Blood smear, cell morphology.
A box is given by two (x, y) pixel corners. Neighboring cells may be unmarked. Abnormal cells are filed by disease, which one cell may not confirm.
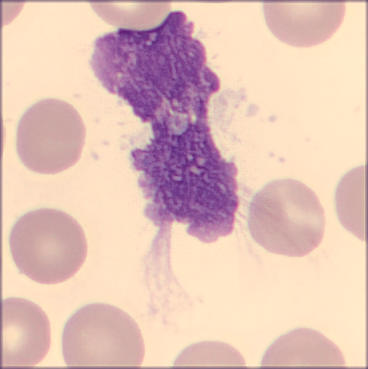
Lysed cell: (91, 10)-(236, 244)